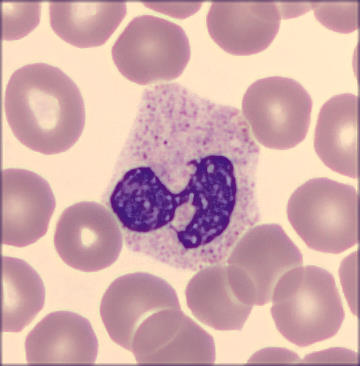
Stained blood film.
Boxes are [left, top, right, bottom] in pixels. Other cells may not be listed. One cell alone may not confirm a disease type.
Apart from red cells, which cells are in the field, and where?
Neutrophil: [103, 81, 262, 274]